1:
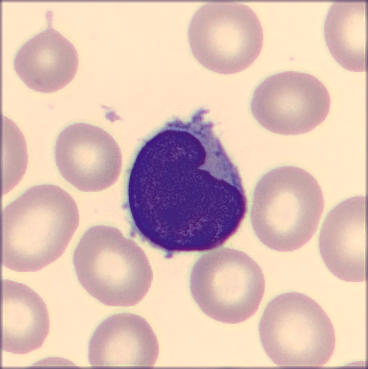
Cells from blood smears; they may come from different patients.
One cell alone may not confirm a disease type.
Sézary cell.
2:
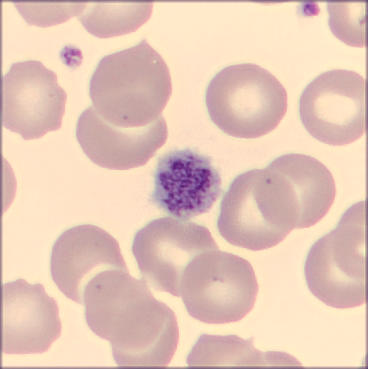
Giant platelet.